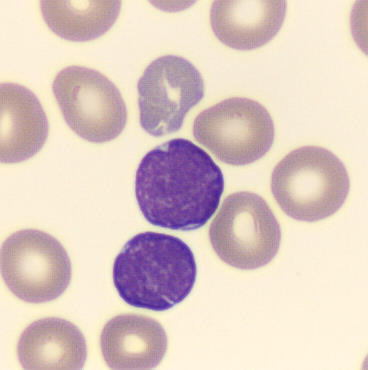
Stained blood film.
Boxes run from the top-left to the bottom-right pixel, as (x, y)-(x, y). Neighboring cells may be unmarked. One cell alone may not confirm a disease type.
(110, 229)-(197, 311): follicular lymphoma cell
(132, 136)-(225, 232): follicular lymphoma cell